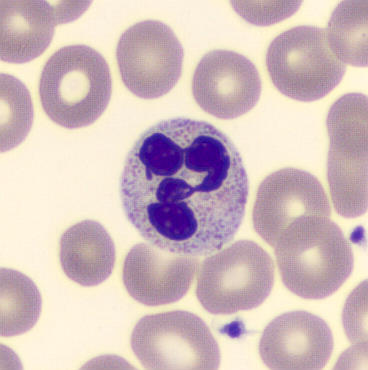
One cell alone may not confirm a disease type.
Blood smear, cell morphology.
Neutrophil.